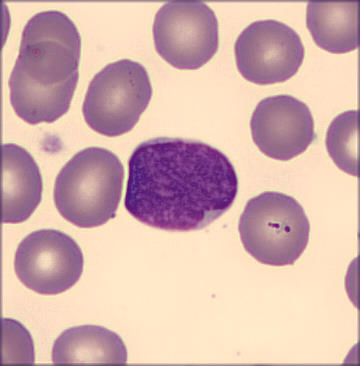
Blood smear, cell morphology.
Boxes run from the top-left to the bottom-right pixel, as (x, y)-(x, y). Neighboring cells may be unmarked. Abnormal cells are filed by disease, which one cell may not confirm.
Follicular lymphoma cell: (123, 134)-(238, 234)